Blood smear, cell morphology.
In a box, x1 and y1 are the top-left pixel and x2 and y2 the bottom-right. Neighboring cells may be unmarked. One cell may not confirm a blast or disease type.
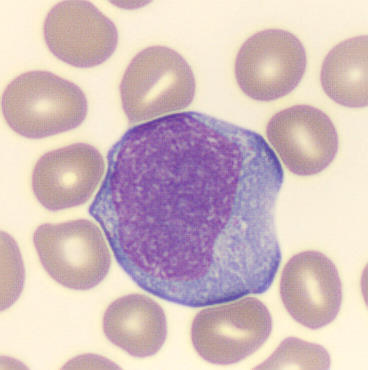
Hyperbasophilic/activated lymphocyte: x1=88 y1=106 x2=283 y2=309